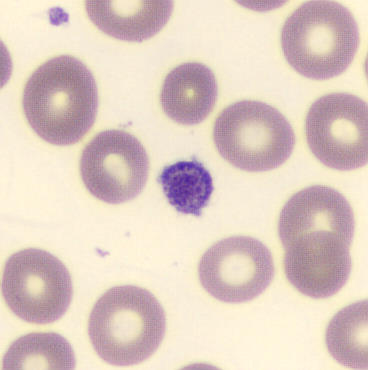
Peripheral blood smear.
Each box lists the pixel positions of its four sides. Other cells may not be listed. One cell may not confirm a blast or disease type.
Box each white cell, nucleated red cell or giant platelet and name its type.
Giant platelet: left=156, top=156, right=215, bottom=217